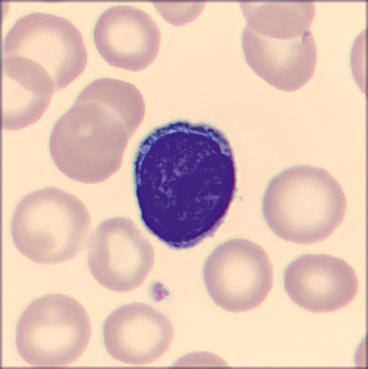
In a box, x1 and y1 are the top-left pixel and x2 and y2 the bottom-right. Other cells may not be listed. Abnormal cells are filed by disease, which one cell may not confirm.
Microscope photo of a blood film.
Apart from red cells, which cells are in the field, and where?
Sézary cell: x1=130 y1=117 x2=238 y2=249